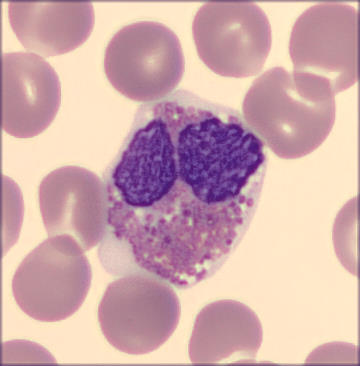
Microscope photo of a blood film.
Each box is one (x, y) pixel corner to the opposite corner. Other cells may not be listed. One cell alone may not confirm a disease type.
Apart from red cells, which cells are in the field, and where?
Eosinophil: (98, 86) to (267, 291)